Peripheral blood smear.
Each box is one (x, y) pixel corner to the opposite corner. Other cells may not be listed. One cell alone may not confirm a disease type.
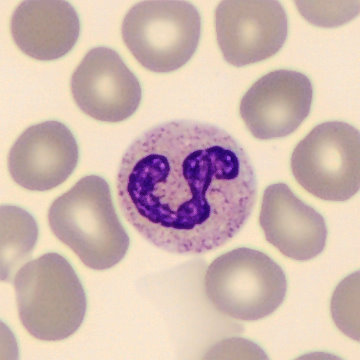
(114, 116) to (258, 256): neutrophil